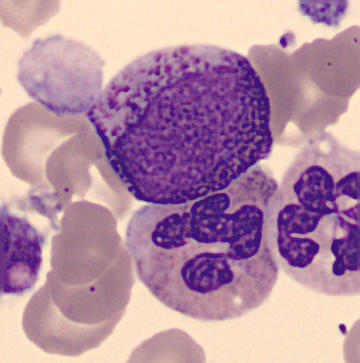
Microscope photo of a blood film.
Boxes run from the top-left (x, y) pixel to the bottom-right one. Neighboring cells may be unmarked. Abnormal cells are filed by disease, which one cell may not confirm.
(90, 40) to (275, 207): promyelocyte